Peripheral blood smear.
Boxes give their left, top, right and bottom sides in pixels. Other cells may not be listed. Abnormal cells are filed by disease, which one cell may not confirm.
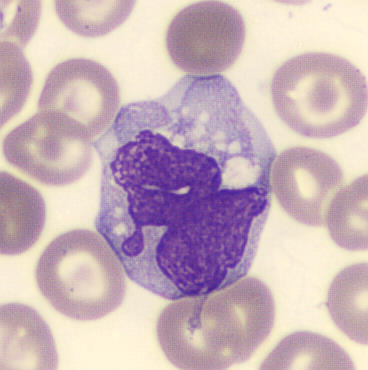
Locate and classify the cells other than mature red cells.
Monocyte: left=92, top=82, right=272, bottom=304